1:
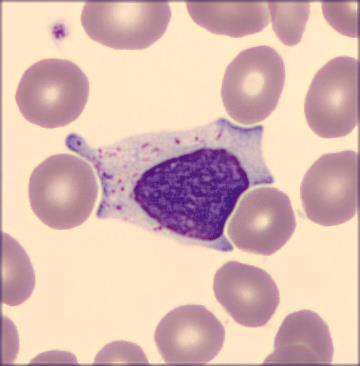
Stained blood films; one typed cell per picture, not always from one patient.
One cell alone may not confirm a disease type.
Large granular lymphocyte.
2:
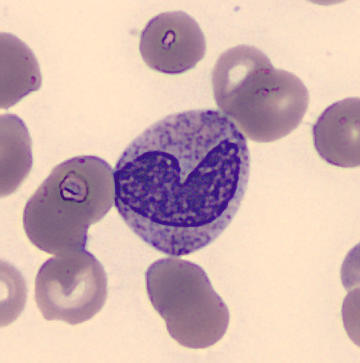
Metamyelocyte.